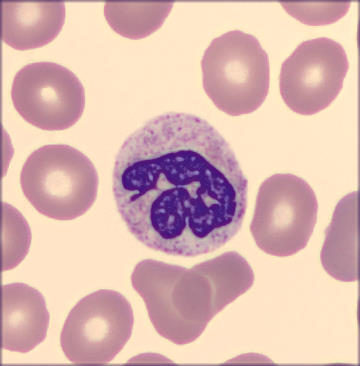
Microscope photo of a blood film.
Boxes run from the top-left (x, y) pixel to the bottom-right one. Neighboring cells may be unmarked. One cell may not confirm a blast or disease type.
Neutrophil: (109, 111) to (249, 260)